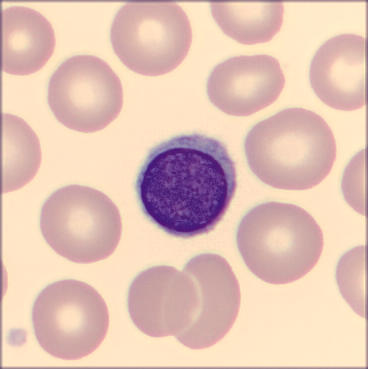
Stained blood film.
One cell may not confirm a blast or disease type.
Lymphocyte.